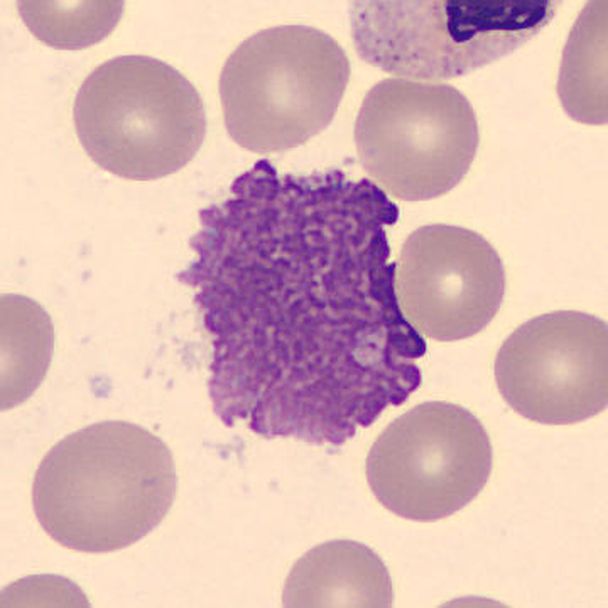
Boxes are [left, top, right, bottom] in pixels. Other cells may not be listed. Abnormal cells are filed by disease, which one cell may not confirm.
Microscope photo of a blood film.
Lysed cell: [180, 157, 427, 449]